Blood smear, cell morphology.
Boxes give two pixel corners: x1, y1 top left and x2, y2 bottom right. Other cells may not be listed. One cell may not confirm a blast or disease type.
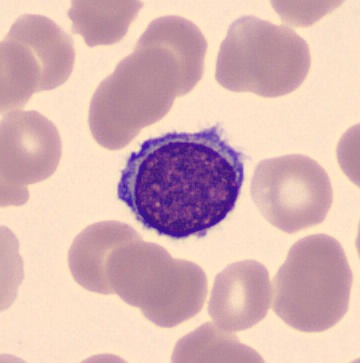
x1=118 y1=125 x2=246 y2=240: marginal zone lymphoma cell